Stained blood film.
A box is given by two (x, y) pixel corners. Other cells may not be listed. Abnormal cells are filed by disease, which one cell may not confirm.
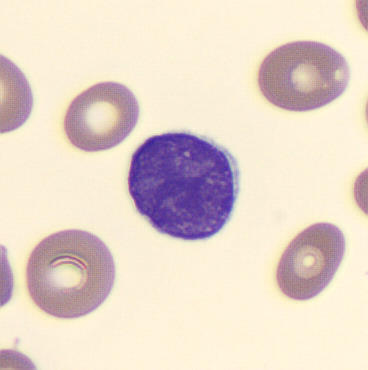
(127, 128)-(243, 241): mantle cell lymphoma cell